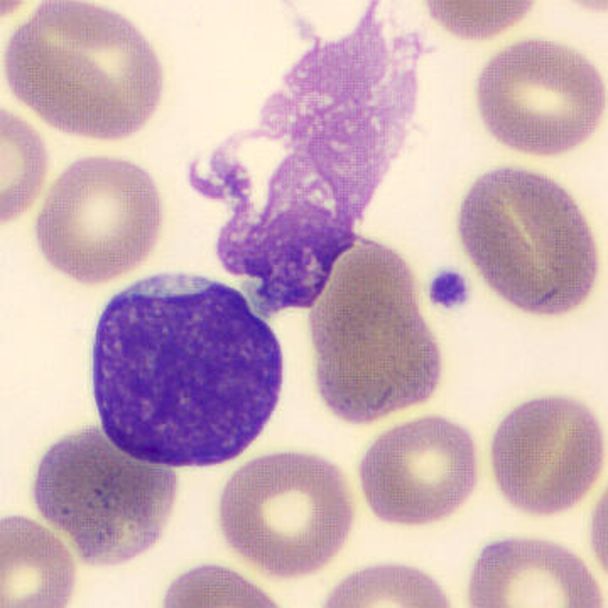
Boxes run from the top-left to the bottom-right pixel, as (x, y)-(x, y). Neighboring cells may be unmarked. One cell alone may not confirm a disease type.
Peripheral blood smear.
Undifferentiated blast: (91, 272)-(290, 474)
Lysed cell: (229, 6)-(385, 306)